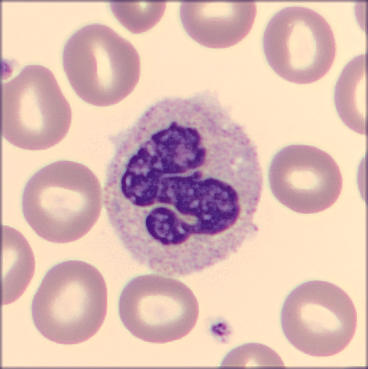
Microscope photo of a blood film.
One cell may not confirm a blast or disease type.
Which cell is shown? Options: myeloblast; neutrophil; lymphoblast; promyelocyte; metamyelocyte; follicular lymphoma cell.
Neutrophil.